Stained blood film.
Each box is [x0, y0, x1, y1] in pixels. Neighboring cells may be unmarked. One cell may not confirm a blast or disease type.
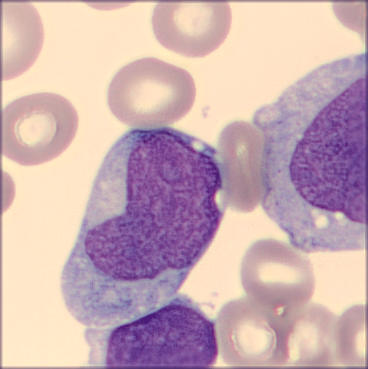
[59, 122, 224, 330]: monoblast
[270, 39, 368, 230]: monoblast